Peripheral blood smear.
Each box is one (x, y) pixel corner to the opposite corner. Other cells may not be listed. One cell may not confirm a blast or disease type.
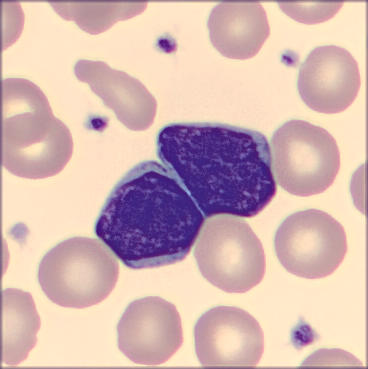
Chronic lymphocytic leukemia cell: (93, 158) to (204, 269)
Chronic lymphocytic leukemia cell: (155, 118) to (276, 219)